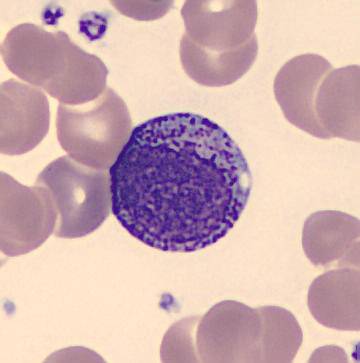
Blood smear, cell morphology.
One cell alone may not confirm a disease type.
Cell type: large granular lymphocyte.